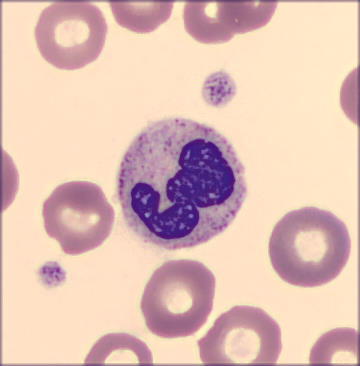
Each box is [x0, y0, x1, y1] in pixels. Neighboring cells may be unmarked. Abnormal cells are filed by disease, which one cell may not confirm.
Peripheral blood smear.
[116, 116, 249, 252]: neutrophil